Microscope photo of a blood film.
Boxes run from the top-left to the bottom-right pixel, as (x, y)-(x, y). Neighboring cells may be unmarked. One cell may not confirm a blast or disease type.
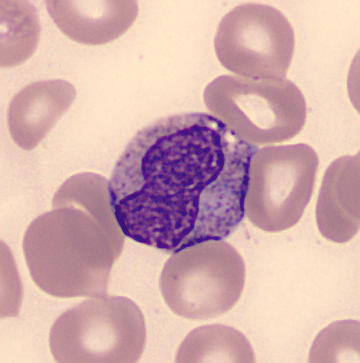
Metamyelocyte: (107, 111)-(252, 254)